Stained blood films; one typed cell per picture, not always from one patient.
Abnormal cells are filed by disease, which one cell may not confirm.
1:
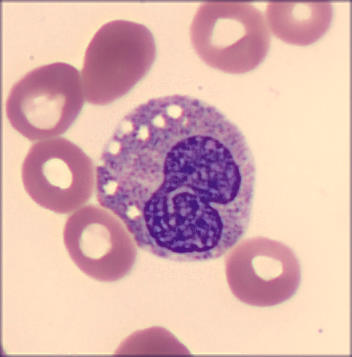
Eosinophil.
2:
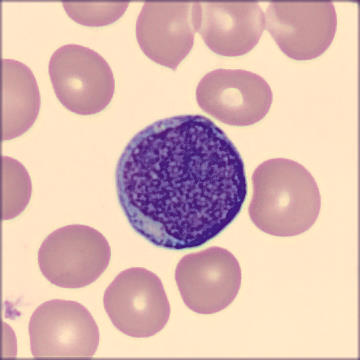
Undifferentiated blast.